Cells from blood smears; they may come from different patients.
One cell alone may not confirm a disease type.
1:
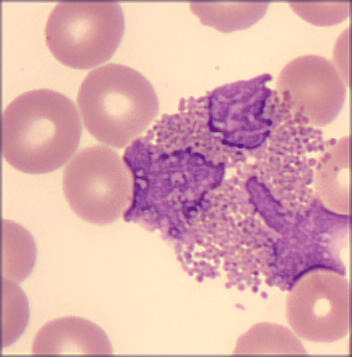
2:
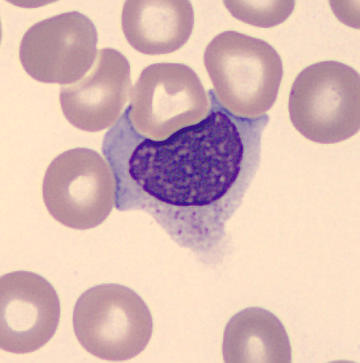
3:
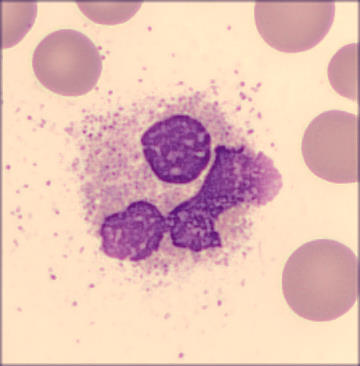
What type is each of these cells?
1: eosinophil
2: hyperbasophilic/activated lymphocyte
3: lysed cell